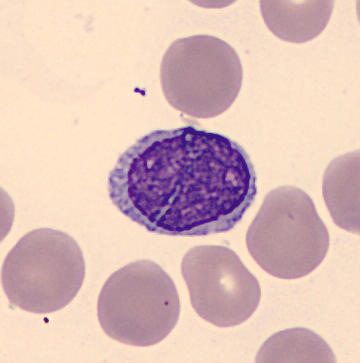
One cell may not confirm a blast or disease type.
Blood smear, cell morphology.
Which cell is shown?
Chronic lymphocytic leukemia cell.